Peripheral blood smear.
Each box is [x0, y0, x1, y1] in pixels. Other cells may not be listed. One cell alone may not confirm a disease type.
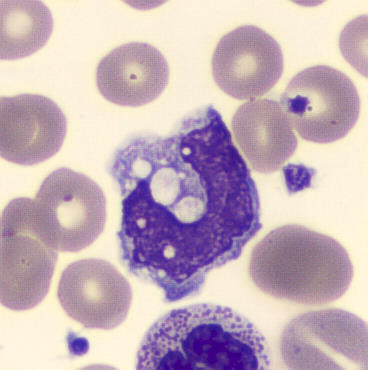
Monocyte: [104, 103, 263, 303]